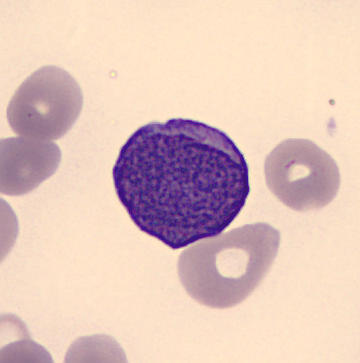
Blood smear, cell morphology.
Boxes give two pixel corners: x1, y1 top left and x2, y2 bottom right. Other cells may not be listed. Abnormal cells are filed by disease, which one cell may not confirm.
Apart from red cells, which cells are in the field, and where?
Acute promyelocytic leukemia (AML-M3) cell: x1=110 y1=115 x2=251 y2=251